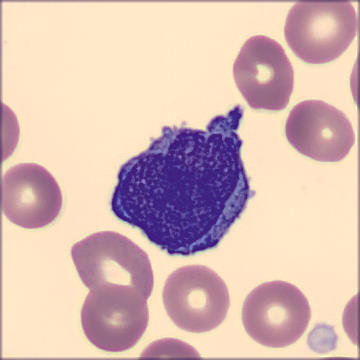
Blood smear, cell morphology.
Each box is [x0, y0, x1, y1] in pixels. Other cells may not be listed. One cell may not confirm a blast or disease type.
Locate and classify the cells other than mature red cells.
Acute promyelocytic leukemia (AML-M3) cell: [110, 111, 253, 258]